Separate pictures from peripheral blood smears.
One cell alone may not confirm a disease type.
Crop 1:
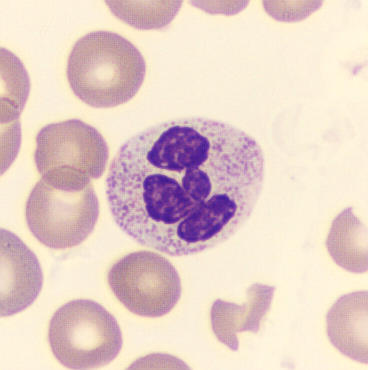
Neutrophil.
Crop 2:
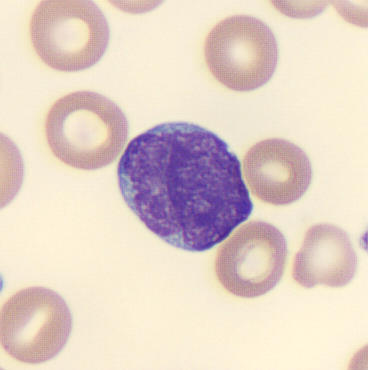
Lymphoblast.